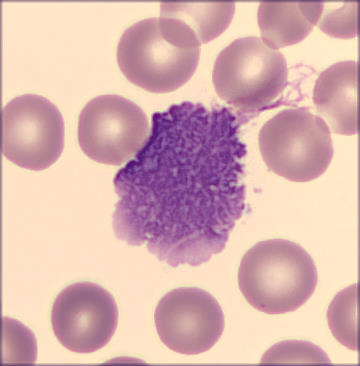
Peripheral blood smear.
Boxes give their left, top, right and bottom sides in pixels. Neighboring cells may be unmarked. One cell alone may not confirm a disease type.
left=111, top=101, right=249, bottom=265: lysed cell